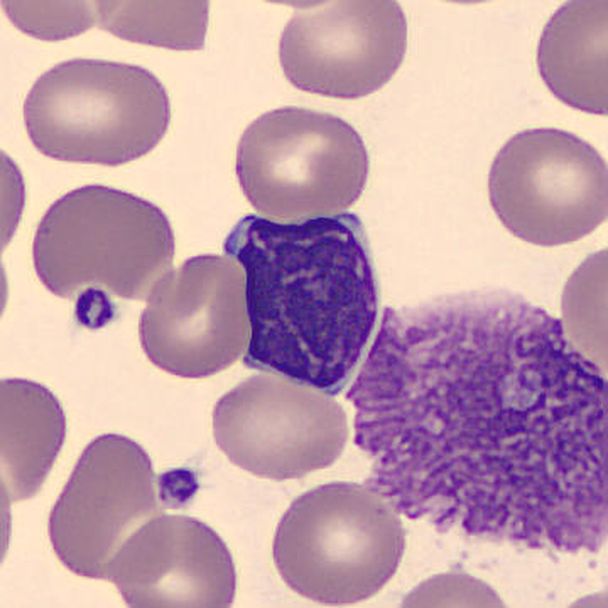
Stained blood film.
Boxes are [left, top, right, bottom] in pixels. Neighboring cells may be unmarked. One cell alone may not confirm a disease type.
Chronic lymphocytic leukemia cell: [224, 207, 384, 392]
Lysed cell: [368, 292, 600, 548]